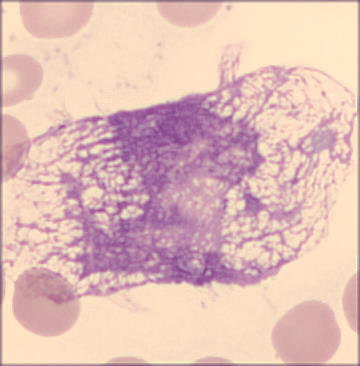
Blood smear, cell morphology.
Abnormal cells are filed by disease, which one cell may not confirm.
Cell type: lysed cell.